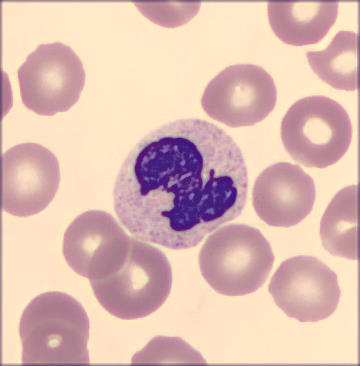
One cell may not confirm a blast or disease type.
Stained blood film.
Cell type: neutrophil.